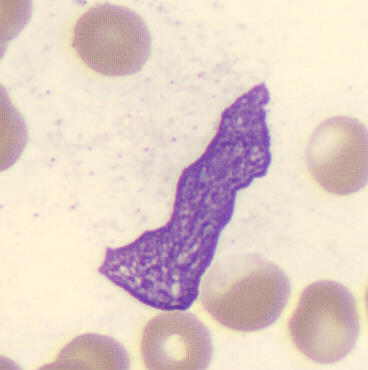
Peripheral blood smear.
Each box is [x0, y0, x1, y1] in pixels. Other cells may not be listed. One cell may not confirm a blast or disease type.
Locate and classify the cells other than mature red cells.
Lysed cell: [87, 67, 290, 304]